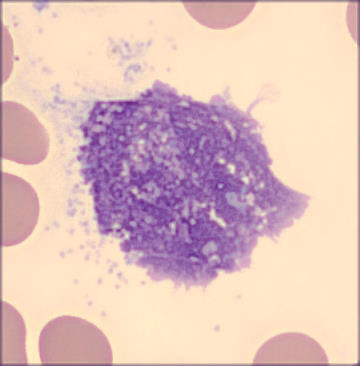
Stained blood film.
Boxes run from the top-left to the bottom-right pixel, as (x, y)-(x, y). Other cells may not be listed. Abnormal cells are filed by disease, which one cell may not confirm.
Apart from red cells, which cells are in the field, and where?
Lysed cell: (77, 81)-(302, 291)